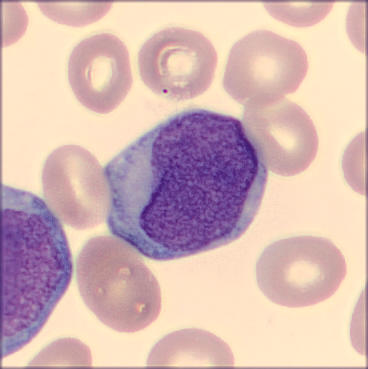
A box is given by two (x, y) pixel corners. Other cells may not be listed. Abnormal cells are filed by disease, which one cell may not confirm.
Blood smear, cell morphology.
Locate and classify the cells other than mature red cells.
Monoblast: (0, 188)-(67, 352)
Monoblast: (103, 105)-(269, 261)